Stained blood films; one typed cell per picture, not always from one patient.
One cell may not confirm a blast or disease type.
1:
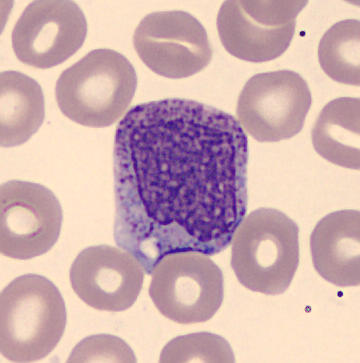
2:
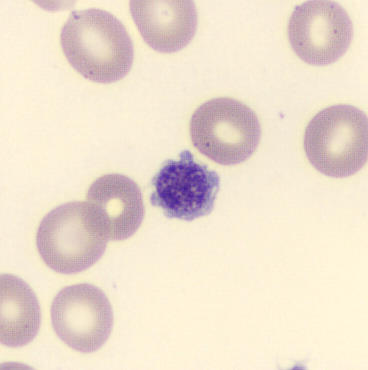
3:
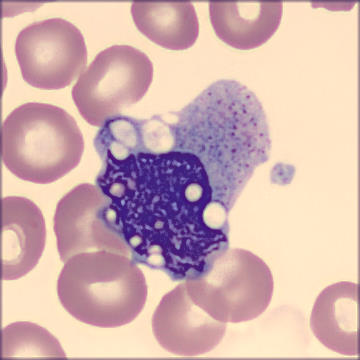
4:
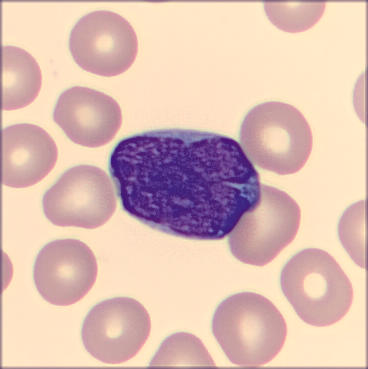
1: myelocyte
2: giant platelet
3: monocyte
4: lymphoblast